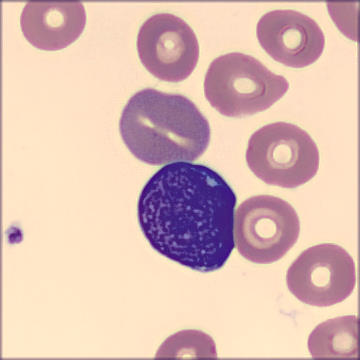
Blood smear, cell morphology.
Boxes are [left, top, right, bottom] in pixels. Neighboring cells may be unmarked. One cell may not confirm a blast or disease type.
Lymphoblast: [136, 159, 236, 272]